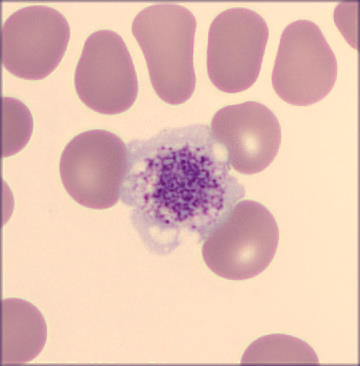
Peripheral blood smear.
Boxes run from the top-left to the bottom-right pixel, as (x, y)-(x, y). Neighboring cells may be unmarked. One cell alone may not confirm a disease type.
Giant platelet: (119, 123)-(241, 256)